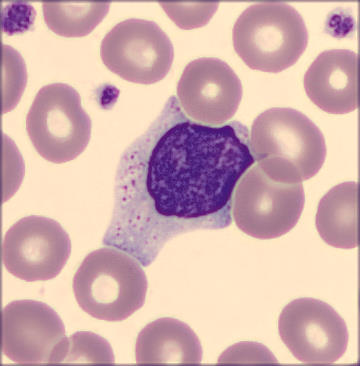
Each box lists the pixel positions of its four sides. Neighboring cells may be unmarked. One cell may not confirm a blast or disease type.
Stained blood film.
left=100, top=98, right=252, bottom=269: large granular lymphocyte